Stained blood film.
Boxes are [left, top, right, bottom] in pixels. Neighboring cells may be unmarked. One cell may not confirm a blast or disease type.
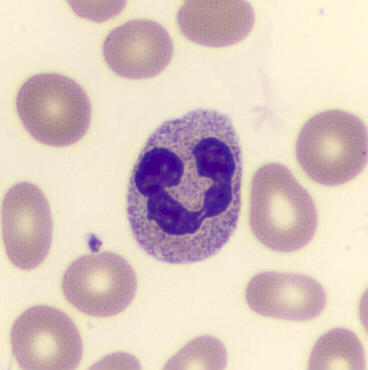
Neutrophil: [124, 107, 247, 267]